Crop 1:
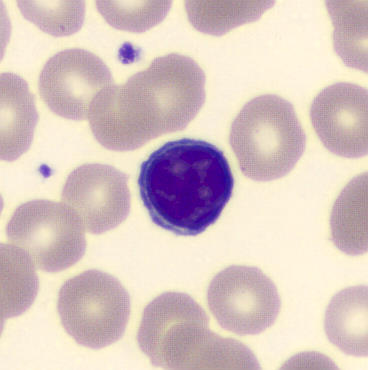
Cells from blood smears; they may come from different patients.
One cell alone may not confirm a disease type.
Chronic lymphocytic leukemia cell.
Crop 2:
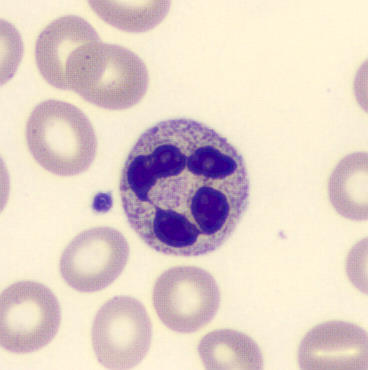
Neutrophil.
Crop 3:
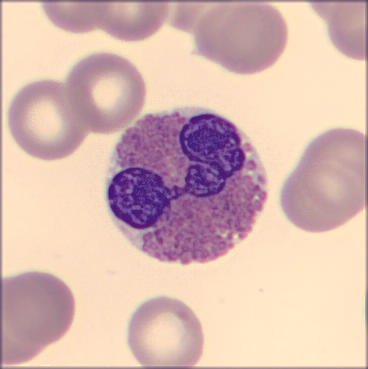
Eosinophil.
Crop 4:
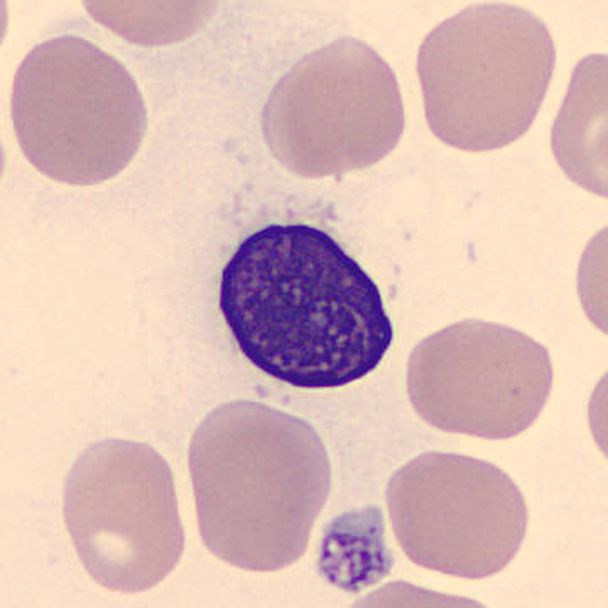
Lysed cell.